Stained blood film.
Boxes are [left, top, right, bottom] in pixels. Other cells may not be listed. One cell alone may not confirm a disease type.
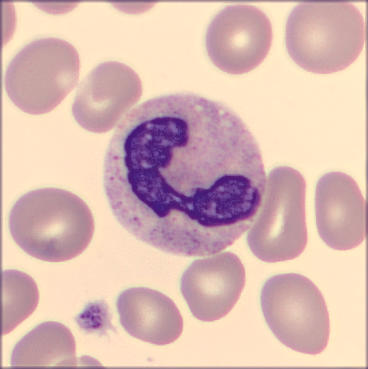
Neutrophil: [101, 91, 265, 257]